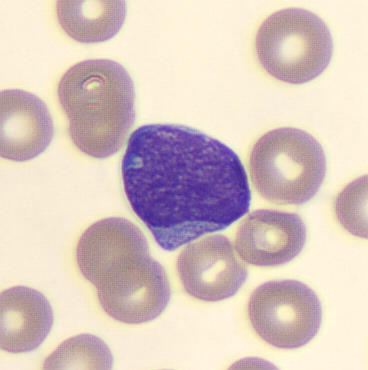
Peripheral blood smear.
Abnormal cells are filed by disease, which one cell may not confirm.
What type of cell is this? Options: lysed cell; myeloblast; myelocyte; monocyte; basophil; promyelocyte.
The cell is a myeloblast.